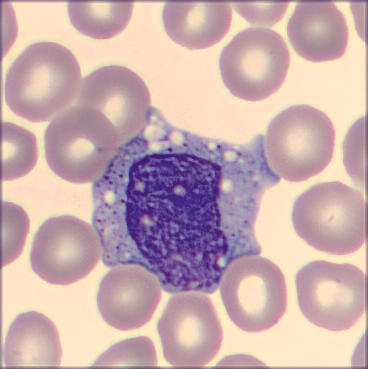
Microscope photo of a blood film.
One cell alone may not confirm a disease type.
This is a monocyte.